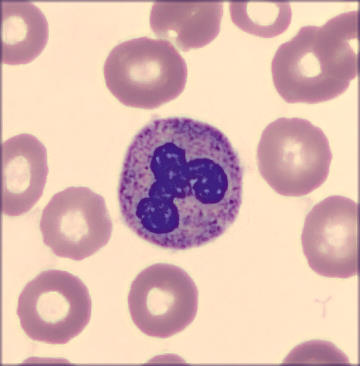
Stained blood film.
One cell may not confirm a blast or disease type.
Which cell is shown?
The cell is a neutrophil.